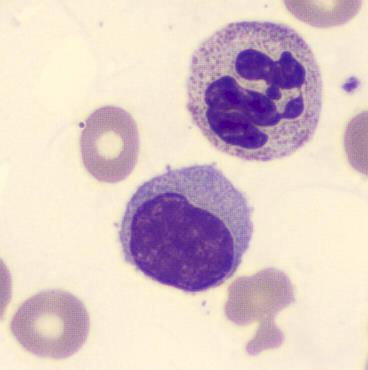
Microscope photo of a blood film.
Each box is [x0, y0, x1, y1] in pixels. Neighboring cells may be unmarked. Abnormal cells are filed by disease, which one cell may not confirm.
[116, 161, 256, 296]: lymphocyte
[183, 17, 325, 166]: neutrophil